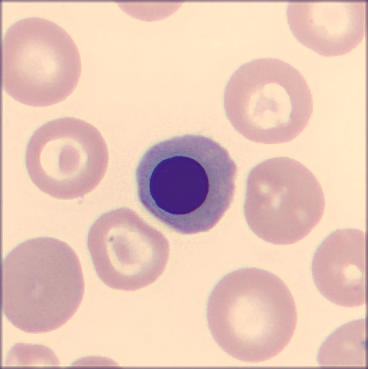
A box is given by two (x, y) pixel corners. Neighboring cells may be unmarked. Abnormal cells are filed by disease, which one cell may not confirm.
Stained blood film.
(134, 133)-(236, 234): erythroblast